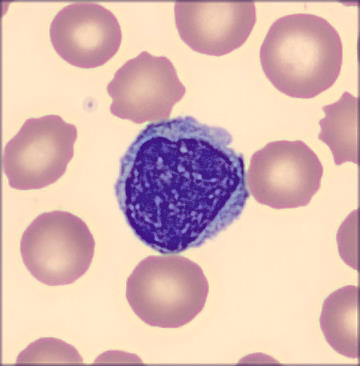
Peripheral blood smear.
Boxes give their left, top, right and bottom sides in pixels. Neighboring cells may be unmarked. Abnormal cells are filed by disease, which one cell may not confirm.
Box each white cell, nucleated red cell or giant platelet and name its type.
Follicular lymphoma cell: left=112, top=114, right=250, bottom=256